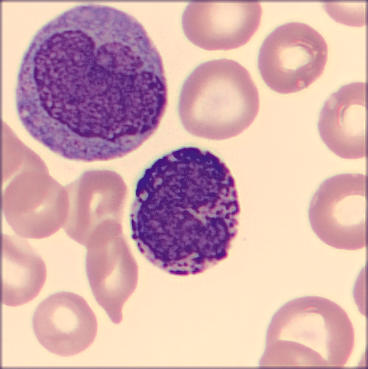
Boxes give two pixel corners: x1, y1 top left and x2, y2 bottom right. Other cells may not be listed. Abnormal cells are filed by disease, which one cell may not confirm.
Microscope photo of a blood film.
Monocyte: x1=13 y1=5 x2=167 y2=164
Basophil: x1=128 y1=143 x2=241 y2=277